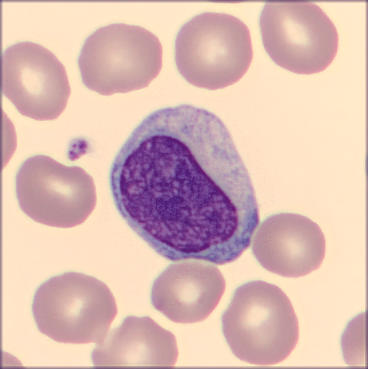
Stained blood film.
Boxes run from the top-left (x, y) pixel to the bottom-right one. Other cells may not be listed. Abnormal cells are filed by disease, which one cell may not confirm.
Hyperbasophilic/activated lymphocyte: (106, 104) to (259, 267)